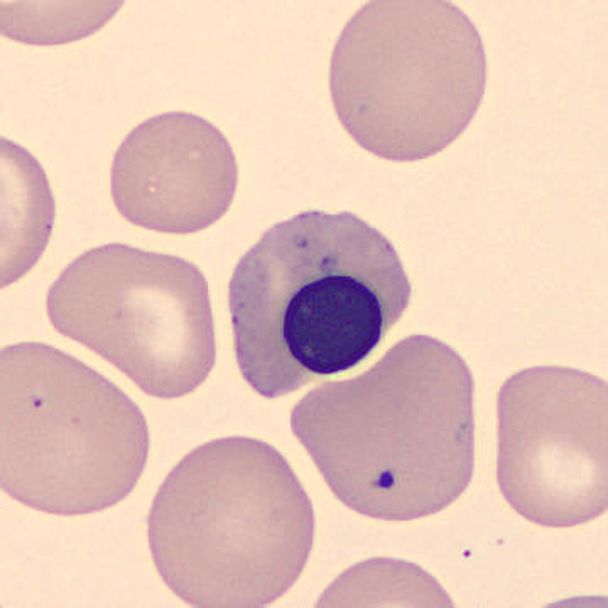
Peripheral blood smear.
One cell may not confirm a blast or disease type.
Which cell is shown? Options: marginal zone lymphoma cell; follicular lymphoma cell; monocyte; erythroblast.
Erythroblast.